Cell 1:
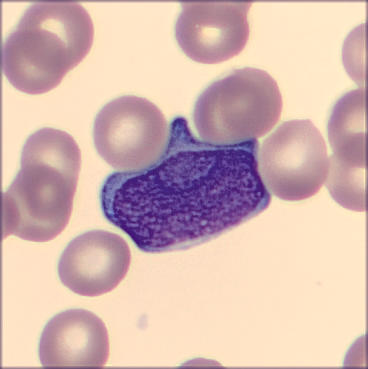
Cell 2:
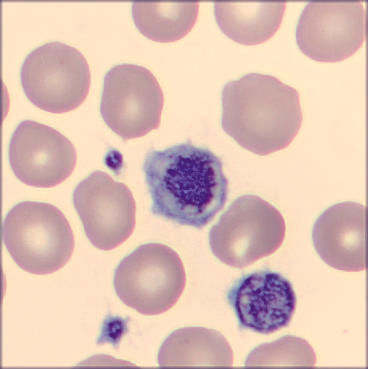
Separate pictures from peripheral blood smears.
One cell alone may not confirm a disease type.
Cell 1: undifferentiated blast
Cell 2: giant platelet